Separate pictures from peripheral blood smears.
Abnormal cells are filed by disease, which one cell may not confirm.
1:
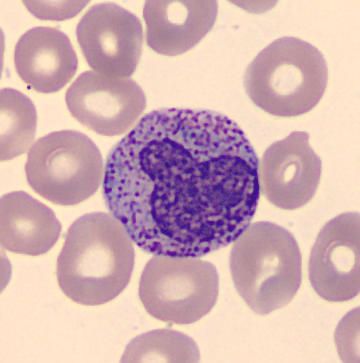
Metamyelocyte.
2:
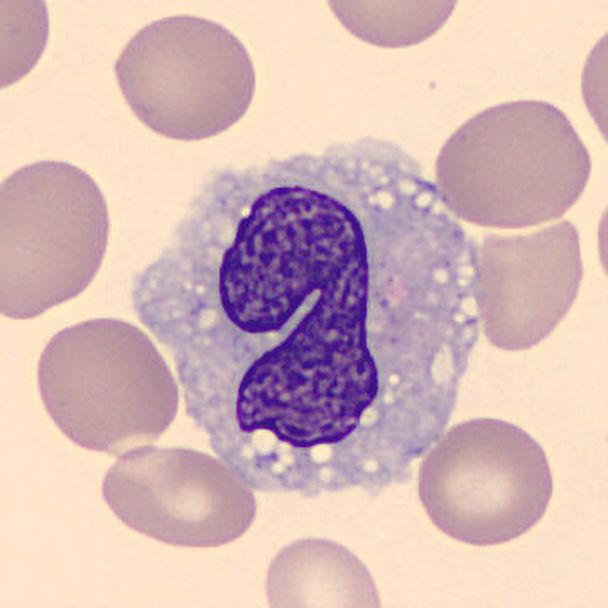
Monocyte.
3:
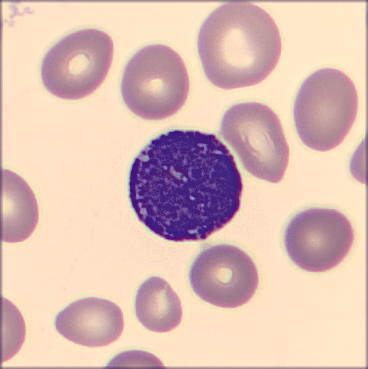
Basophil.